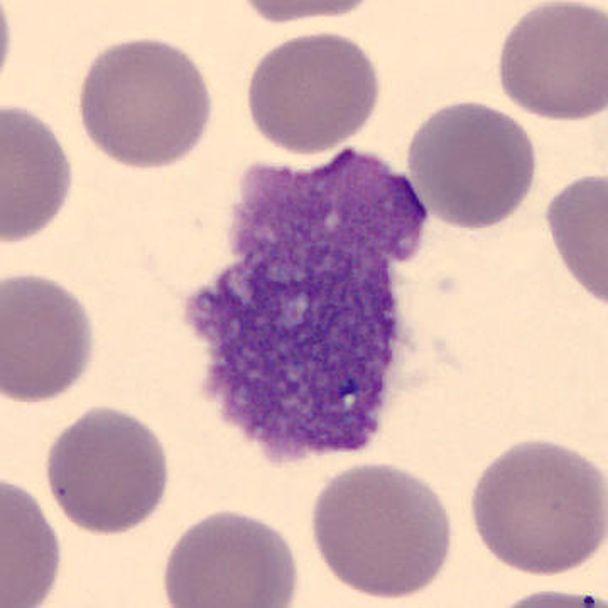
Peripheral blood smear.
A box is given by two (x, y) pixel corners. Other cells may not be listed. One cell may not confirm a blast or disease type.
Lysed cell: (184, 150)-(424, 463)